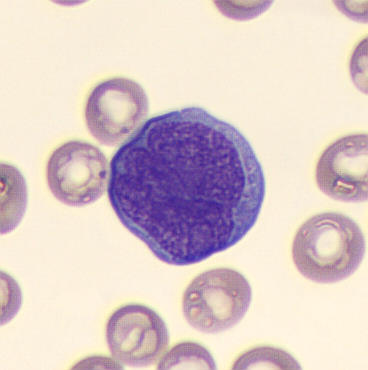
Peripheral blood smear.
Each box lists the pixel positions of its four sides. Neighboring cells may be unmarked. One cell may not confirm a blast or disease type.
Acute promyelocytic leukemia (AML-M3) cell: left=104, top=103, right=270, bottom=270